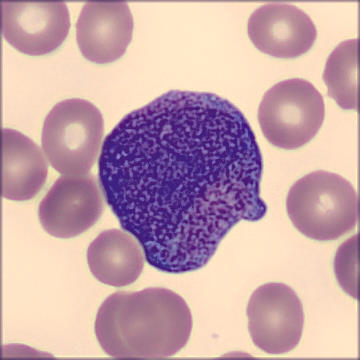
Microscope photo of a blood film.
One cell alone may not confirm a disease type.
Acute promyelocytic leukemia (AML-M3) cell.